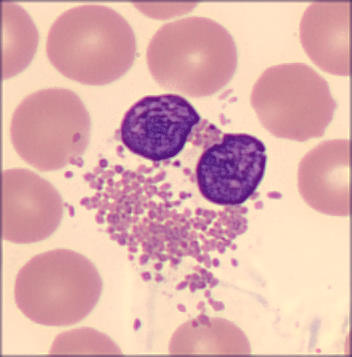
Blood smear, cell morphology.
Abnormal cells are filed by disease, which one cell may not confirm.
The cell is an eosinophil.